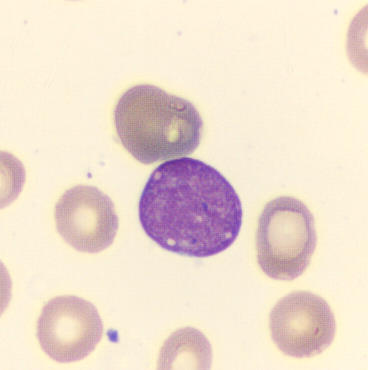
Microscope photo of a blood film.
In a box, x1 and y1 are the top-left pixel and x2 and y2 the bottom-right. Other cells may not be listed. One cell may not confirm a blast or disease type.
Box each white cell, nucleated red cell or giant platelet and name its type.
Lymphoblast: x1=135 y1=154 x2=245 y2=261